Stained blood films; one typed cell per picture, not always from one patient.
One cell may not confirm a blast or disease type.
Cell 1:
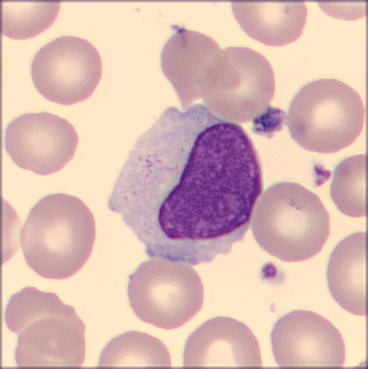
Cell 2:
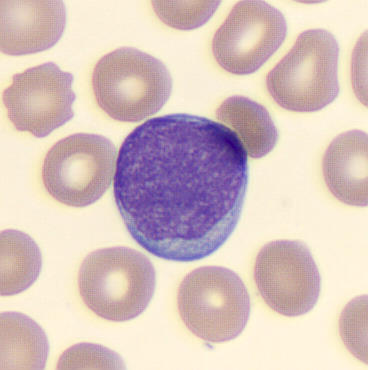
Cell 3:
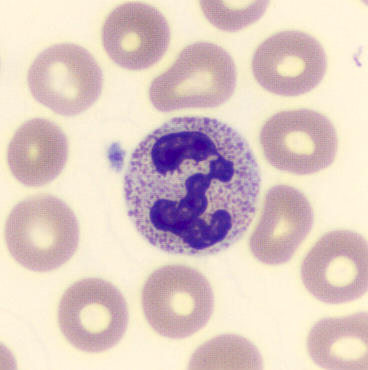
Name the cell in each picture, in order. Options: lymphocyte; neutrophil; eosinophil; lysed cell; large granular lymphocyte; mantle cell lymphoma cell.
Cell 1: large granular lymphocyte
Cell 2: mantle cell lymphoma cell
Cell 3: neutrophil